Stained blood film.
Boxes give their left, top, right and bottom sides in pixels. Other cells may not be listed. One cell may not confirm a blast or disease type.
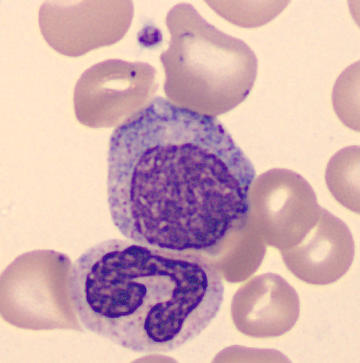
left=103, top=97, right=254, bottom=256: myelocyte